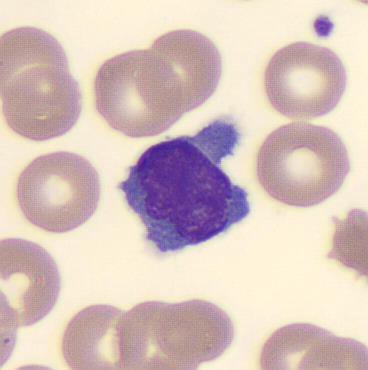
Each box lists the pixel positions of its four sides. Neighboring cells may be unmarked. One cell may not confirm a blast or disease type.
Blood smear, cell morphology.
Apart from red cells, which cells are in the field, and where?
Marginal zone lymphoma cell: left=120, top=117, right=253, bottom=258